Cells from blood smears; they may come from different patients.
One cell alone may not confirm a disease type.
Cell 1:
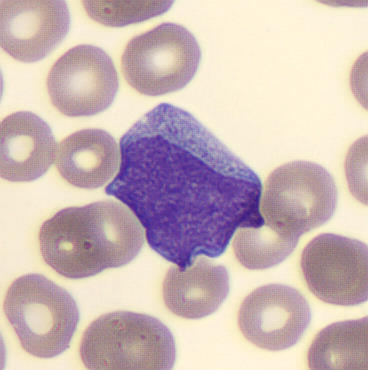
Myeloblast.
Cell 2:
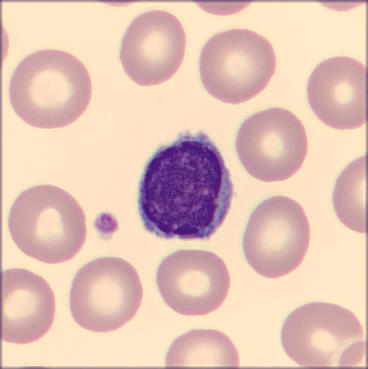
Lymphocyte.